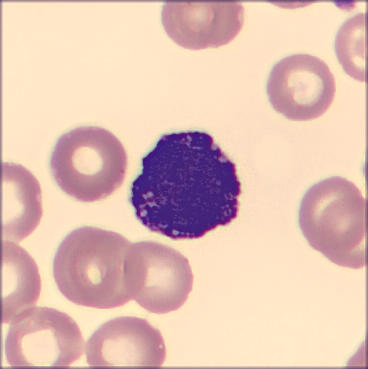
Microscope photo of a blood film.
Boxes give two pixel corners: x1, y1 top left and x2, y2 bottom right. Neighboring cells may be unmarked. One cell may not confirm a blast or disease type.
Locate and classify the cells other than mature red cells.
Basophil: x1=129 y1=127 x2=241 y2=240